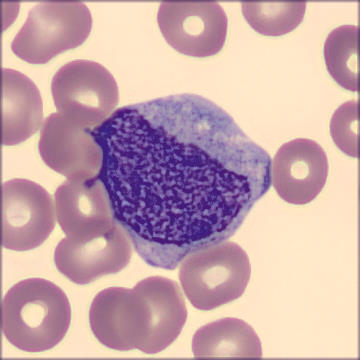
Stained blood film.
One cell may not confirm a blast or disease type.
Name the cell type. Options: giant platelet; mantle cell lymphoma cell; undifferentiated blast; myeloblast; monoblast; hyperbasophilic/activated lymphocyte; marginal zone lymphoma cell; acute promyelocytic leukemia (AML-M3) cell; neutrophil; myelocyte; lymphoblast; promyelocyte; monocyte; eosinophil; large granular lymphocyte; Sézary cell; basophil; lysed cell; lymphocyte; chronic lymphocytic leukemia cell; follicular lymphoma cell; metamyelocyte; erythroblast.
The cell is an acute promyelocytic leukemia (AML-M3) cell.